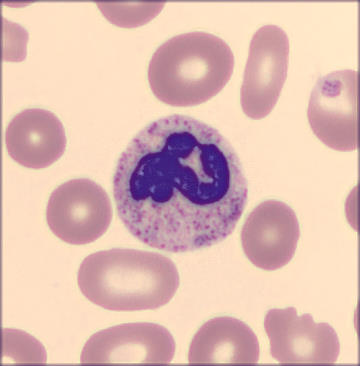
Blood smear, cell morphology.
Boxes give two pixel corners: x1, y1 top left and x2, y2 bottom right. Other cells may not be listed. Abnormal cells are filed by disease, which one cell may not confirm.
x1=110 y1=113 x2=248 y2=255: neutrophil